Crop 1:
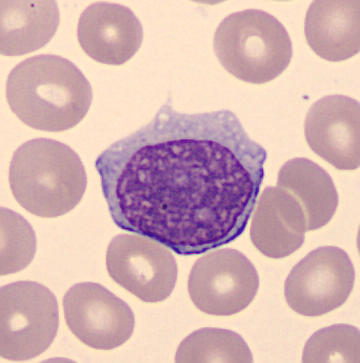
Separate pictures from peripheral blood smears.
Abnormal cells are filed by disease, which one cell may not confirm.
Mantle cell lymphoma cell.
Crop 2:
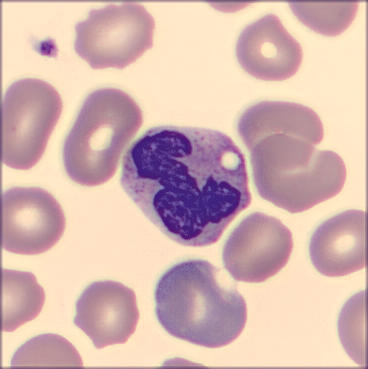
Neutrophil.
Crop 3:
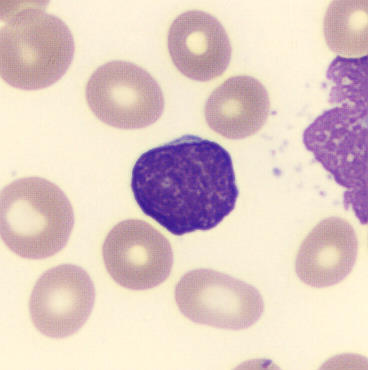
Mantle cell lymphoma cell.
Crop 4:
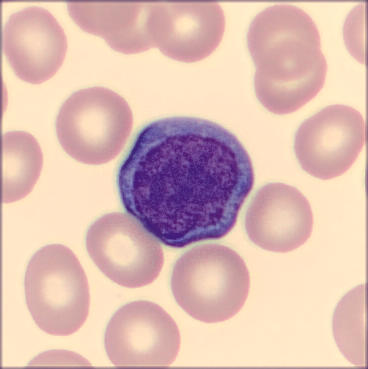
Hyperbasophilic/activated lymphocyte.